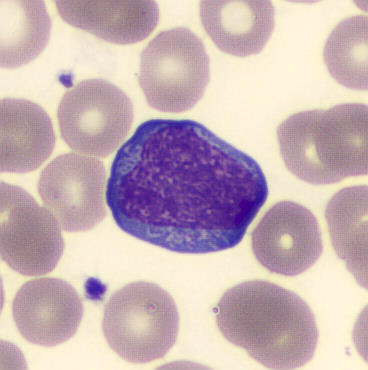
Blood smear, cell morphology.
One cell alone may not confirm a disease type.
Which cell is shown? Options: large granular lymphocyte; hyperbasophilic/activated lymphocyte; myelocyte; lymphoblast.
The cell is a hyperbasophilic/activated lymphocyte.